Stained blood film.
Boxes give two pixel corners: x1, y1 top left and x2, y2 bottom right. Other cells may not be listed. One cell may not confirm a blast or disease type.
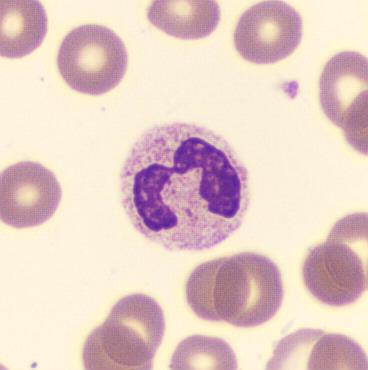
x1=118 y1=119 x2=253 y2=255: neutrophil